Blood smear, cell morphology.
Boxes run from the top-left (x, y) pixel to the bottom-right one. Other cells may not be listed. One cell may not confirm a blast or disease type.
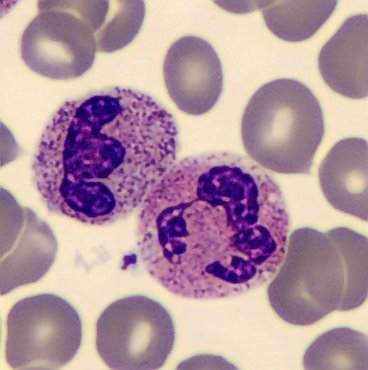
Neutrophil: (30, 84) to (181, 226)
Neutrophil: (135, 150) to (291, 302)